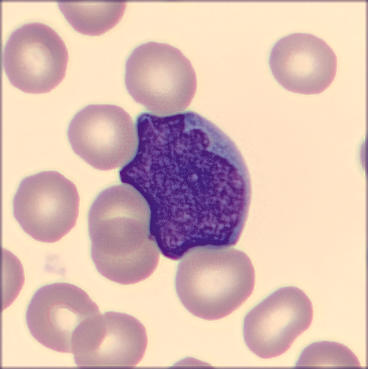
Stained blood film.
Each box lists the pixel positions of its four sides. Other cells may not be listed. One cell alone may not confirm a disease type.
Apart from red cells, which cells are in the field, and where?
Lymphoblast: left=117, top=104, right=253, bottom=260